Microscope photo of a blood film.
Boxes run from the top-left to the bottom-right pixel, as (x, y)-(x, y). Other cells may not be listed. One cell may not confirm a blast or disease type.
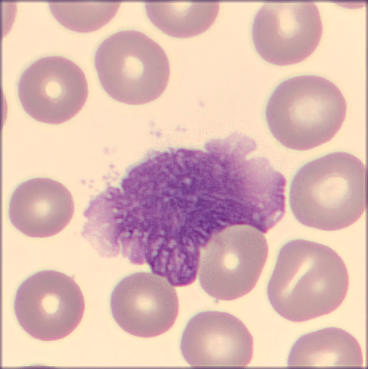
(84, 136)-(280, 290): lysed cell